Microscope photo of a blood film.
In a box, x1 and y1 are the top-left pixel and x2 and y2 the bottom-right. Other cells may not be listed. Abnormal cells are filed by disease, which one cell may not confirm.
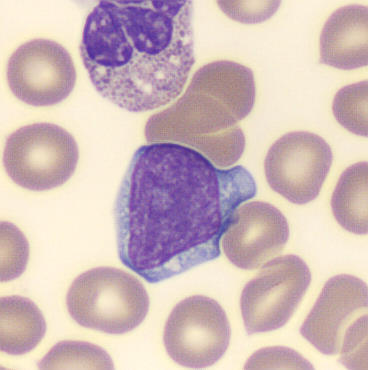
Neutrophil: x1=78 y1=0 x2=198 y2=116
Hyperbasophilic/activated lymphocyte: x1=110 y1=139 x2=252 y2=285